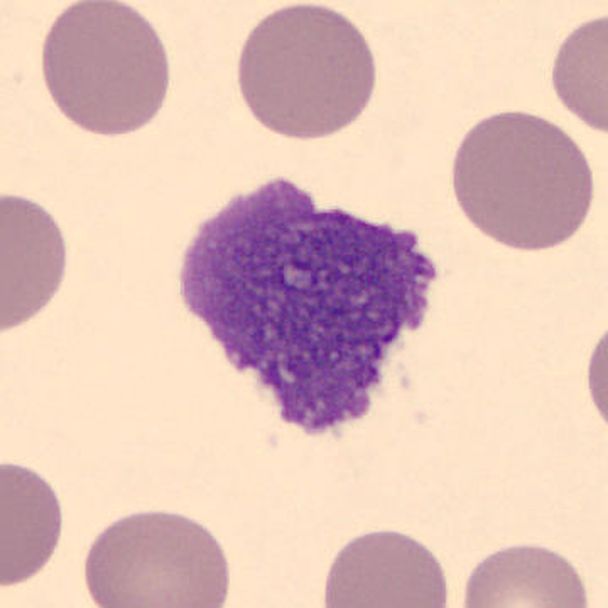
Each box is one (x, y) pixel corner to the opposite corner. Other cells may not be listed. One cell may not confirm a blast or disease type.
Blood smear, cell morphology.
(179, 180) to (436, 435): lysed cell